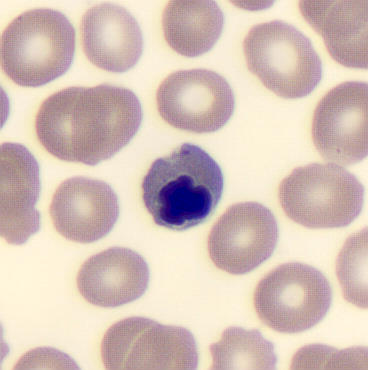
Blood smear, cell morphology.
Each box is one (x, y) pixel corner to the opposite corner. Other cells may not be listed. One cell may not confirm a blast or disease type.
Erythroblast: (140, 139) to (225, 231)